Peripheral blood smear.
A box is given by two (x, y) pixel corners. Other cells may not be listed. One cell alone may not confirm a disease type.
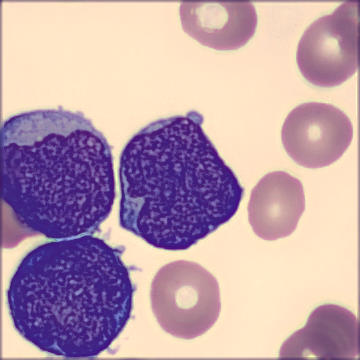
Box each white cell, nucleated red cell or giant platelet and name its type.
3 cells are marked: undifferentiated blast (3).
Undifferentiated blast: (1, 103)-(117, 241)
Undifferentiated blast: (5, 236)-(137, 358)
Undifferentiated blast: (117, 110)-(245, 252)